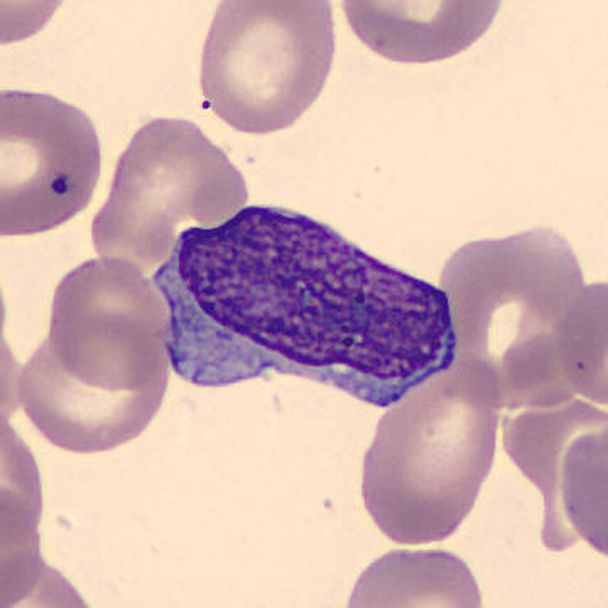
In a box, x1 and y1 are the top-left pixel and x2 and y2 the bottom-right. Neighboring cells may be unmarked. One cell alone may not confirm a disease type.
Blood smear, cell morphology.
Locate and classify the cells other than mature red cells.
Myeloblast: x1=151 y1=200 x2=448 y2=406